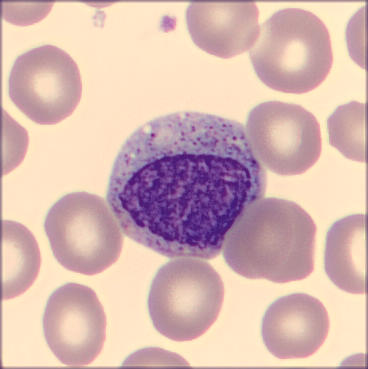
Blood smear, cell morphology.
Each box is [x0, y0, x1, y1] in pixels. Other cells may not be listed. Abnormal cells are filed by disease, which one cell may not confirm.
Myelocyte: [106, 107, 266, 259]